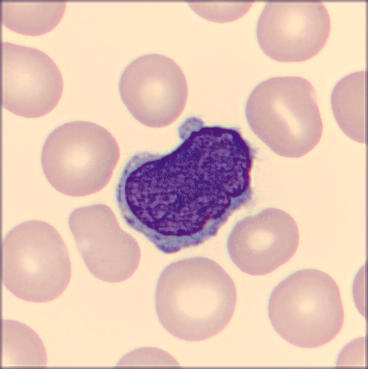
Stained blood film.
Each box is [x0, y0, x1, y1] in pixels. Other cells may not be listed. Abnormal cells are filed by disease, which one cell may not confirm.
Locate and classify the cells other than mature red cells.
Sézary cell: [116, 115, 257, 254]